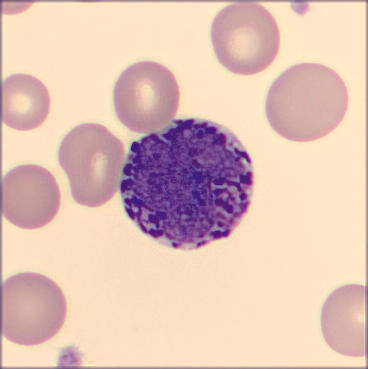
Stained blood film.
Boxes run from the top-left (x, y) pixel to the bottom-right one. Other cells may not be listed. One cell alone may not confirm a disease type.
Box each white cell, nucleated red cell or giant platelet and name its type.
Basophil: (118, 115) to (256, 251)